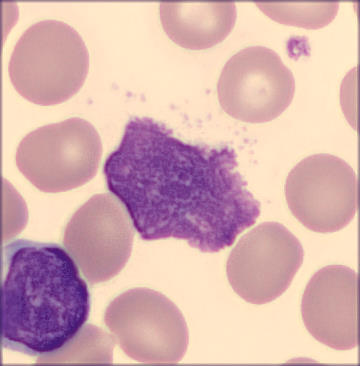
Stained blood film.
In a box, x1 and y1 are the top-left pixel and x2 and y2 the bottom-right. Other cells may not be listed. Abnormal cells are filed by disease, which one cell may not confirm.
Lysed cell: x1=101 y1=117 x2=257 y2=254